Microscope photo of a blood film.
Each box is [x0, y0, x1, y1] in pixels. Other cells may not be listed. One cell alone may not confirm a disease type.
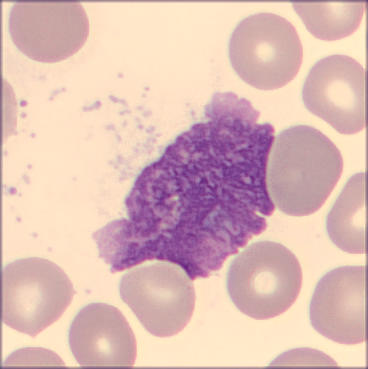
[109, 94, 279, 280]: lysed cell